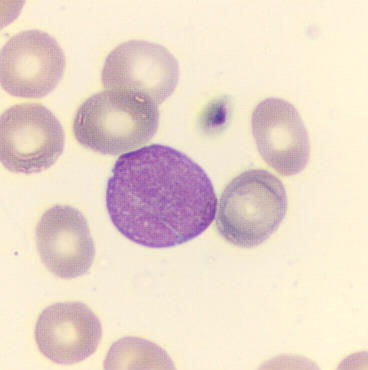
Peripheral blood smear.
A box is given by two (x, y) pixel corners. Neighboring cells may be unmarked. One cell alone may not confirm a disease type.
(103, 140)-(217, 250): lymphoblast